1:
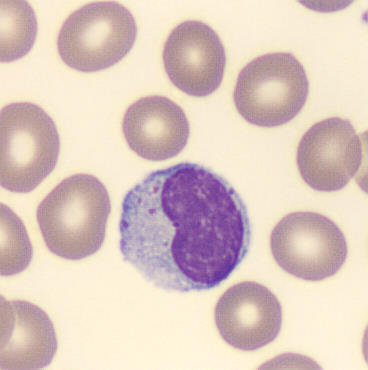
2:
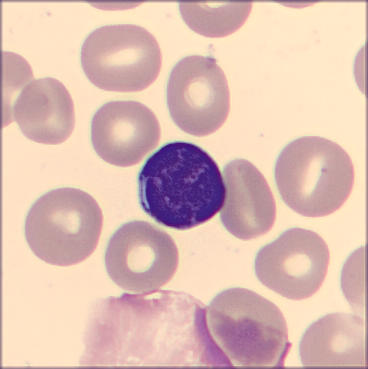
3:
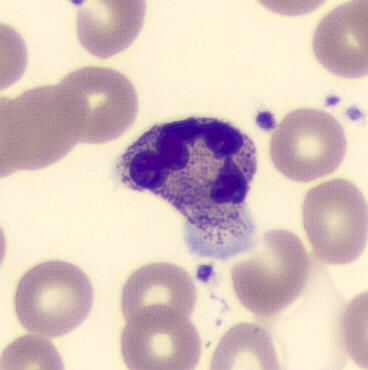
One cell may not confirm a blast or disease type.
Separate pictures from peripheral blood smears.
1: large granular lymphocyte
2: chronic lymphocytic leukemia cell
3: neutrophil